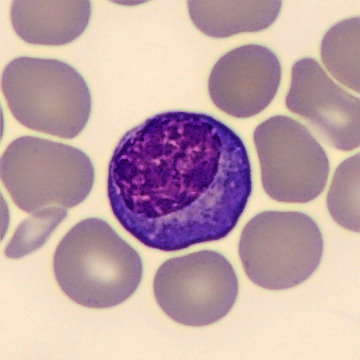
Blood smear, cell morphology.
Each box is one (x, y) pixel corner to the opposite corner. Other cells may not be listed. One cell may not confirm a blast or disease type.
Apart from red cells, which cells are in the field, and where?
Hyperbasophilic/activated lymphocyte: (103, 104) to (255, 252)